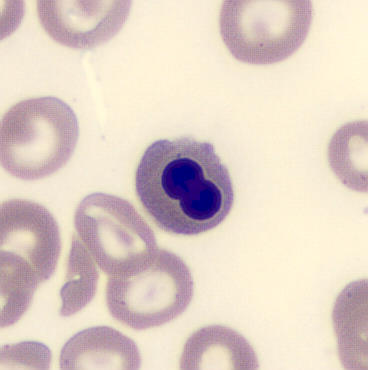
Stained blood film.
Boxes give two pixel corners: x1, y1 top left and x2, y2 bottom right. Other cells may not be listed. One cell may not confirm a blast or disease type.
Erythroblast: x1=134 y1=134 x2=235 y2=237